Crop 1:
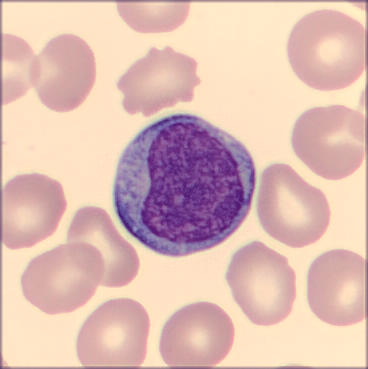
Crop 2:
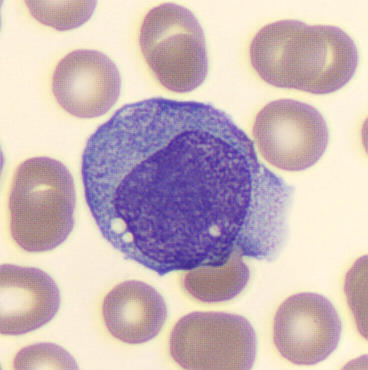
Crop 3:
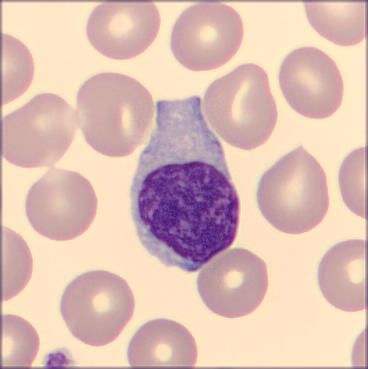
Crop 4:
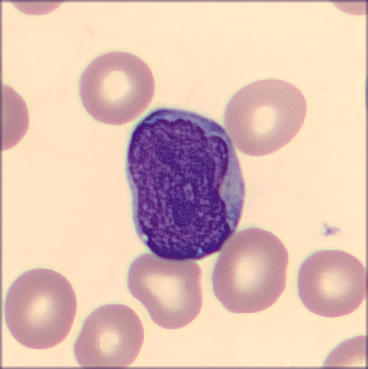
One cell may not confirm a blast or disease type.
Stained blood films; one typed cell per picture, not always from one patient.
Crop 1: hyperbasophilic/activated lymphocyte
Crop 2: monoblast
Crop 3: chronic lymphocytic leukemia cell
Crop 4: lymphoblast